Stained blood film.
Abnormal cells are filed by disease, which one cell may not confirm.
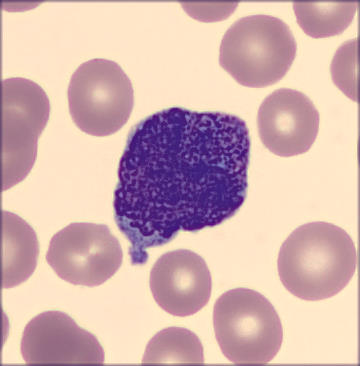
Acute promyelocytic leukemia (AML-M3) cell.